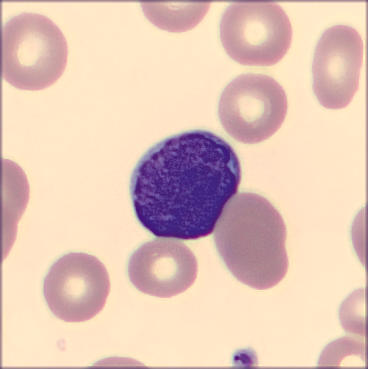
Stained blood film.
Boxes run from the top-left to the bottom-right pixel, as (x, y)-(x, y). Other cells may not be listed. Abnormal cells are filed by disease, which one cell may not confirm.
Lymphoblast: (128, 128)-(242, 239)